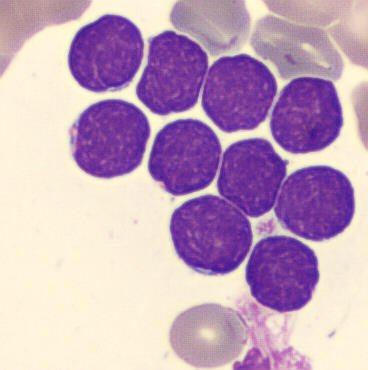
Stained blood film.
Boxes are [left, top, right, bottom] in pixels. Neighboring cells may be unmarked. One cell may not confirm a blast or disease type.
8 cells are marked: follicular lymphoma cell (8).
[66, 98, 151, 179]: follicular lymphoma cell
[138, 29, 208, 114]: follicular lymphoma cell
[147, 118, 221, 196]: follicular lymphoma cell
[157, 193, 249, 273]: follicular lymphoma cell
[202, 52, 278, 131]: follicular lymphoma cell
[242, 234, 319, 314]: follicular lymphoma cell
[273, 152, 353, 249]: follicular lymphoma cell
[278, 57, 346, 161]: follicular lymphoma cell